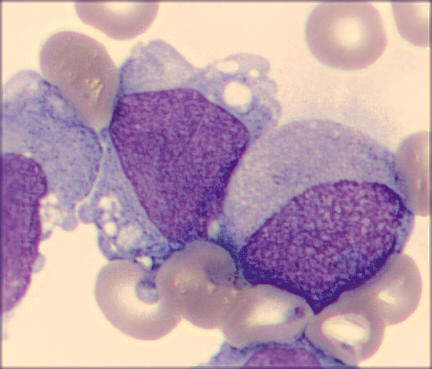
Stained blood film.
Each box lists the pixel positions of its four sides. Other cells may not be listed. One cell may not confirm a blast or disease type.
left=101, top=47, right=276, bottom=256: monoblast
left=227, top=113, right=417, bottom=294: monoblast